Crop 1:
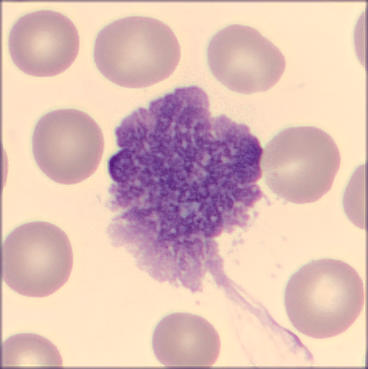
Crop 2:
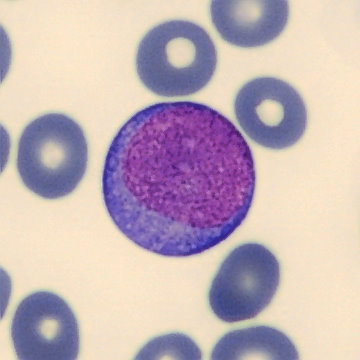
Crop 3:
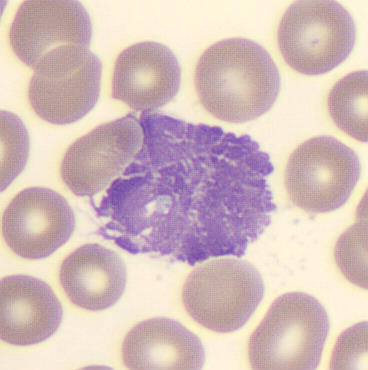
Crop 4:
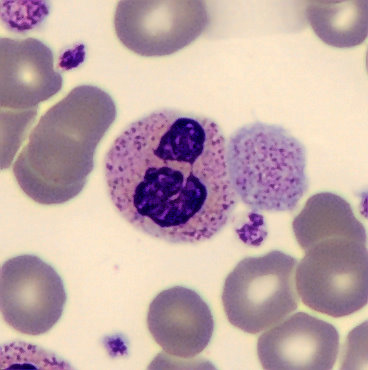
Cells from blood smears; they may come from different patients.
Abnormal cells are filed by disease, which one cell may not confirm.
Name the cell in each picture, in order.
Crop 1: lysed cell
Crop 2: undifferentiated blast
Crop 3: lysed cell
Crop 4: neutrophil